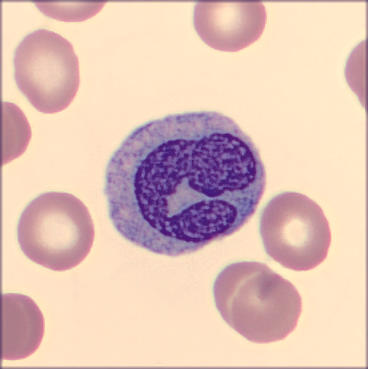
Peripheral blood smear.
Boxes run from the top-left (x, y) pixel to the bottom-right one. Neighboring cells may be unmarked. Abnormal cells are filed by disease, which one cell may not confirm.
Monocyte: (103, 106) to (266, 257)